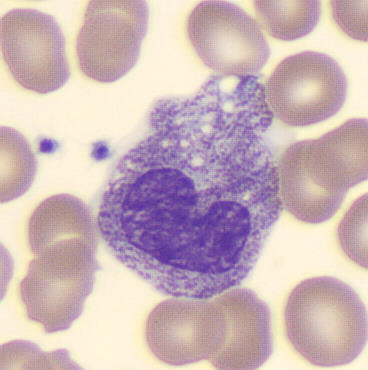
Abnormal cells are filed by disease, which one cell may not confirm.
Stained blood film.
Cell type: metamyelocyte.